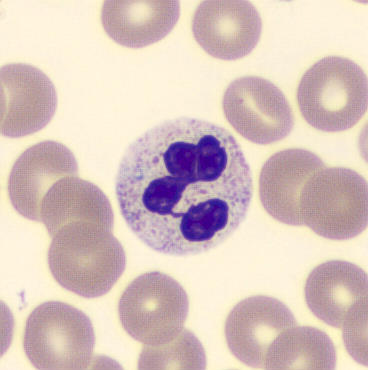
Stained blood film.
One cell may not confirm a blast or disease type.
Neutrophil.